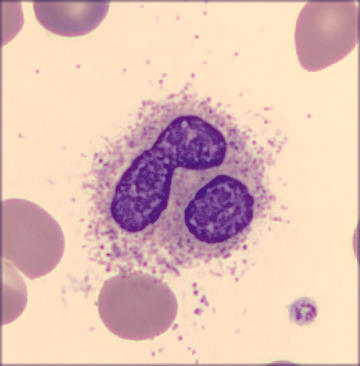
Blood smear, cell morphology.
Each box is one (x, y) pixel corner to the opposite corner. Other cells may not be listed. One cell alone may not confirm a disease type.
Lysed cell: (88, 92) to (267, 282)